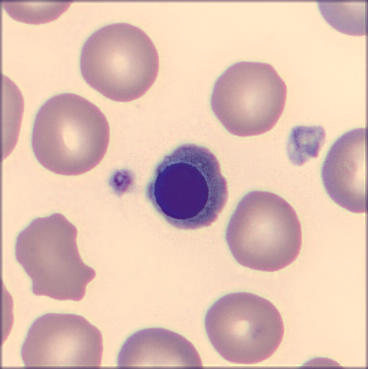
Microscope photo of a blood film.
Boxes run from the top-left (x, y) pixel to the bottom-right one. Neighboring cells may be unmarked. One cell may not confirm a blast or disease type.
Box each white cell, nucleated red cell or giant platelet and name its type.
Erythroblast: (145, 143) to (229, 230)